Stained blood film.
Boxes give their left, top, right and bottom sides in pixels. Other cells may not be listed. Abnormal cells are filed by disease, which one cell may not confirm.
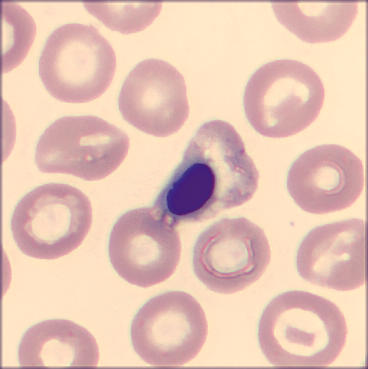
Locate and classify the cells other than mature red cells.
Erythroblast: left=152, top=118, right=258, bottom=222